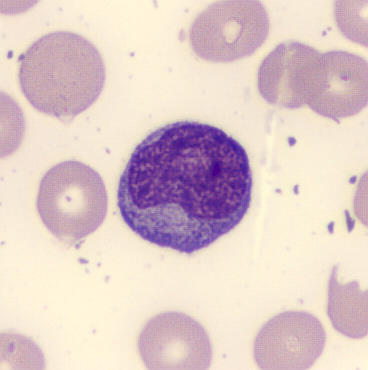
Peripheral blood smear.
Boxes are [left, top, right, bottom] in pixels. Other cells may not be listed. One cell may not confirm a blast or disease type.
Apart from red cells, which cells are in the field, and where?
Lymphoblast: [114, 117, 259, 259]